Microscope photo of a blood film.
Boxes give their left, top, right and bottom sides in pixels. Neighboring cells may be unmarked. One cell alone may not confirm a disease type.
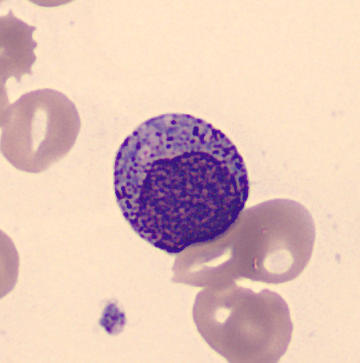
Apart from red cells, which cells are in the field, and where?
Promyelocyte: left=110, top=112, right=251, bottom=273